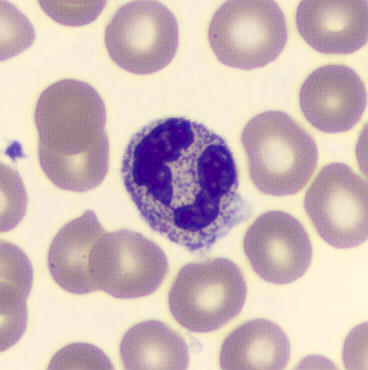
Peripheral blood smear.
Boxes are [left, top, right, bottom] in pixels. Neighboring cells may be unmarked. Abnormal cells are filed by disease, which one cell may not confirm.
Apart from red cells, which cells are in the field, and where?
Neutrophil: [120, 111, 245, 254]